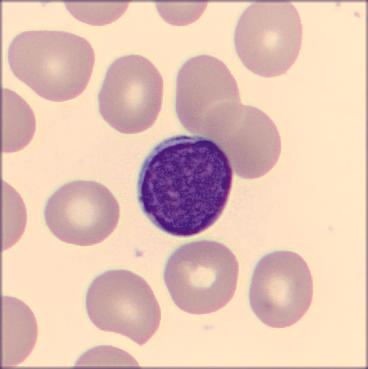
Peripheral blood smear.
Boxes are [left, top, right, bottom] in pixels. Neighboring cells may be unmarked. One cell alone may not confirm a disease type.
[134, 133, 233, 237]: chronic lymphocytic leukemia cell